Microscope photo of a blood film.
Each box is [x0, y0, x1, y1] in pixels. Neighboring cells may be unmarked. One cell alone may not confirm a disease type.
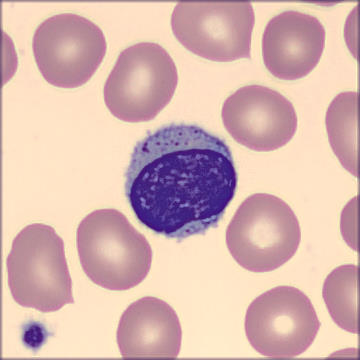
[124, 121, 238, 240]: large granular lymphocyte